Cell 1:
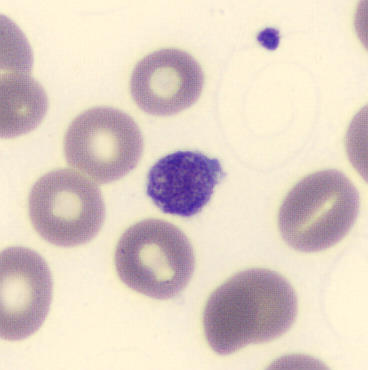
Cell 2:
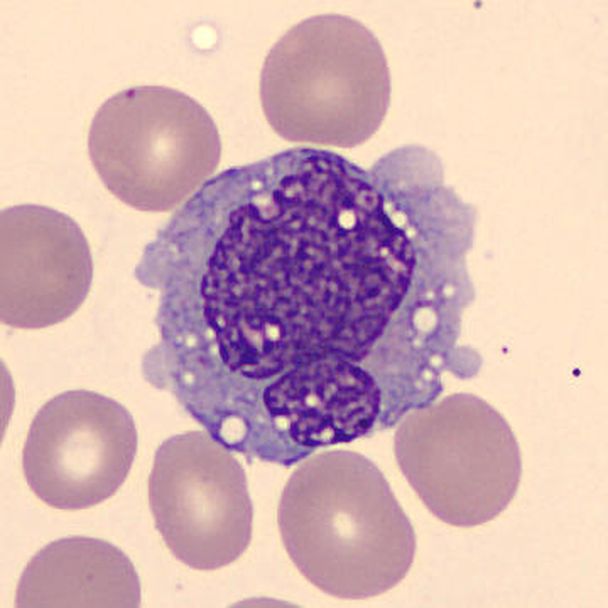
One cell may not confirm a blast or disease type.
Cells from blood smears; they may come from different patients.
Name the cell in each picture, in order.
Cell 1: giant platelet
Cell 2: monoblast